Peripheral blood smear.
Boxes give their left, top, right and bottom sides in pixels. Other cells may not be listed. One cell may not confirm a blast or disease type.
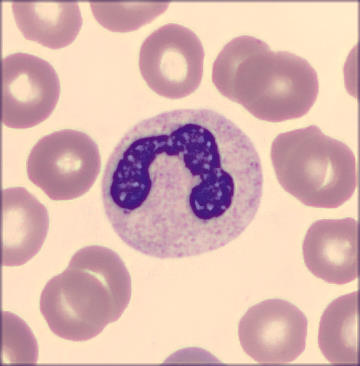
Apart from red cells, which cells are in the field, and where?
Neutrophil: left=101, top=105, right=263, bottom=259